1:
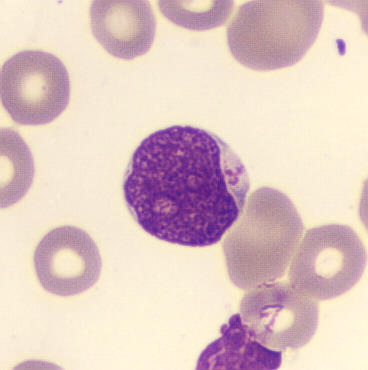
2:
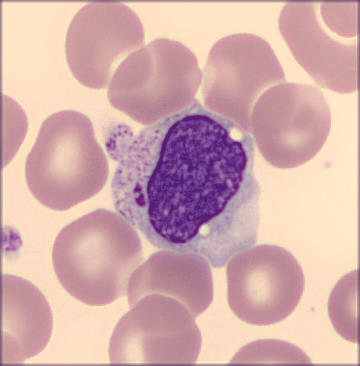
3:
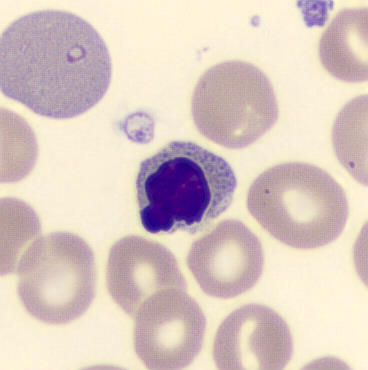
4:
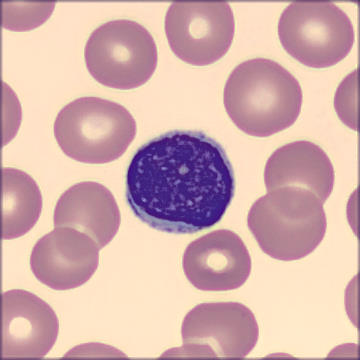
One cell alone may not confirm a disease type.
Stained blood films; one typed cell per picture, not always from one patient.
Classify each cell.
1: myeloblast
2: large granular lymphocyte
3: erythroblast
4: chronic lymphocytic leukemia cell